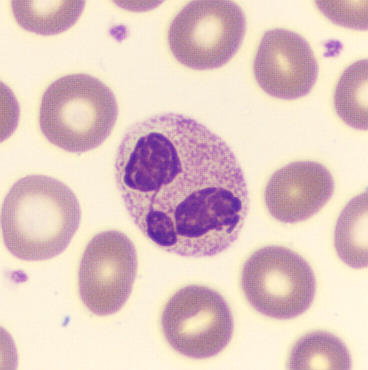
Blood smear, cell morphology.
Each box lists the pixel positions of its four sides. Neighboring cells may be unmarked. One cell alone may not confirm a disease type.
Neutrophil: left=114, top=106, right=250, bottom=261